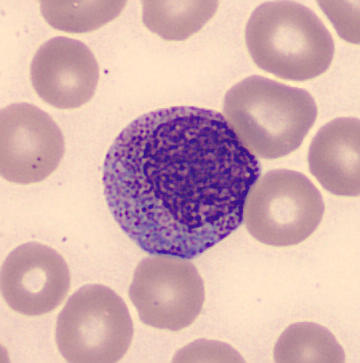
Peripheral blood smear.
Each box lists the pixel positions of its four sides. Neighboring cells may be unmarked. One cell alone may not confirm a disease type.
Myelocyte: left=100, top=104, right=260, bottom=259